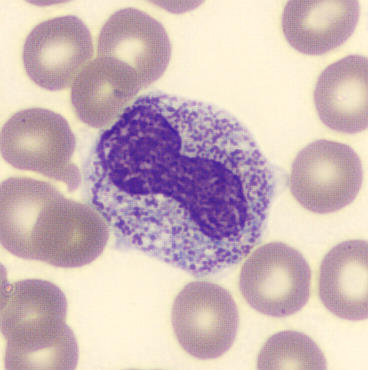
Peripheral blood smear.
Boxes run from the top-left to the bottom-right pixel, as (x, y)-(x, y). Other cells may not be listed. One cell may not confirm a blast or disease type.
Metamyelocyte: (84, 86)-(276, 280)